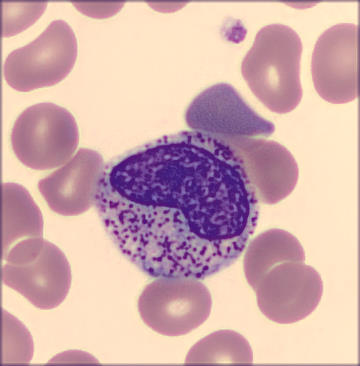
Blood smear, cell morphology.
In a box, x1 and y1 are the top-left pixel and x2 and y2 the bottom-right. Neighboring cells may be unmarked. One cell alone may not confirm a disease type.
x1=92 y1=128 x2=258 y2=280: metamyelocyte